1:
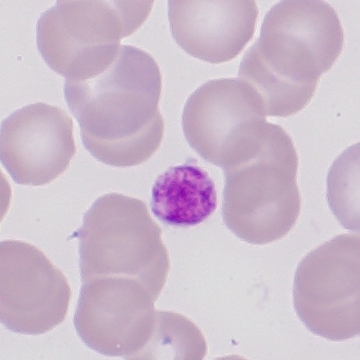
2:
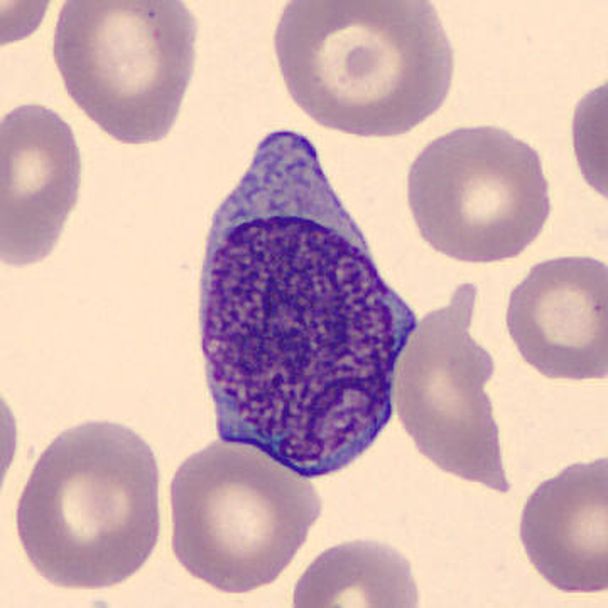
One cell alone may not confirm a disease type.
Cells from blood smears; they may come from different patients.
1: giant platelet
2: myeloblast